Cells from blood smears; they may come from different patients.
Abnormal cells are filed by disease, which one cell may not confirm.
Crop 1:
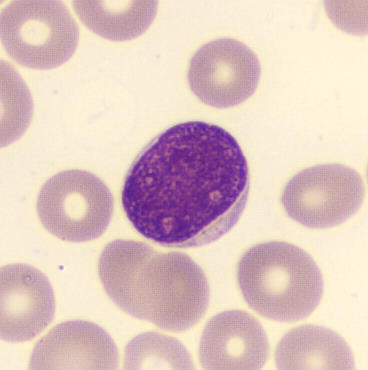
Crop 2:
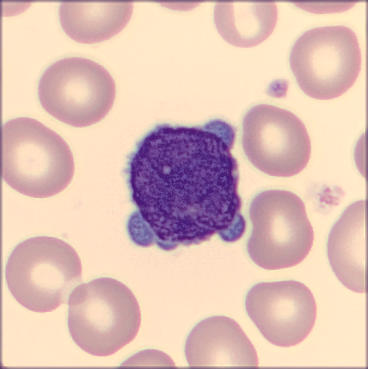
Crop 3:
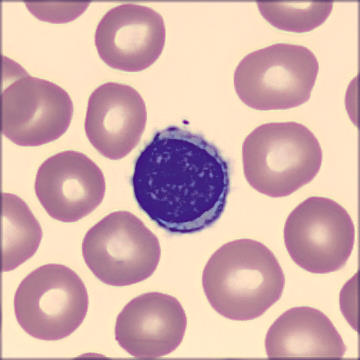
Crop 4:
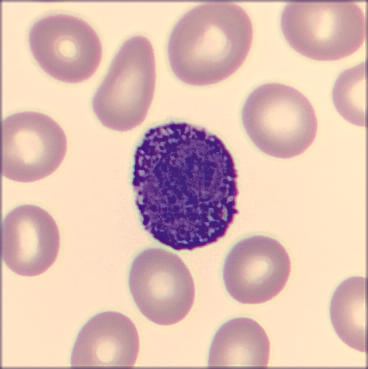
Crop 1: myeloblast
Crop 2: Sézary cell
Crop 3: chronic lymphocytic leukemia cell
Crop 4: basophil